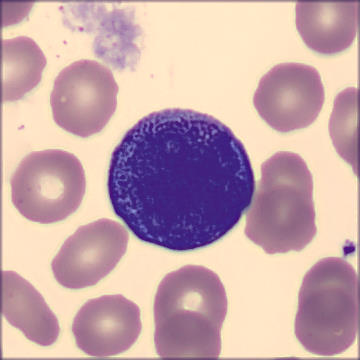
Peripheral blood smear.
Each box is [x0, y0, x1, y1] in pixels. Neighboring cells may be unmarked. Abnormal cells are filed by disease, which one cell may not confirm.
[105, 104, 256, 251]: acute promyelocytic leukemia (AML-M3) cell